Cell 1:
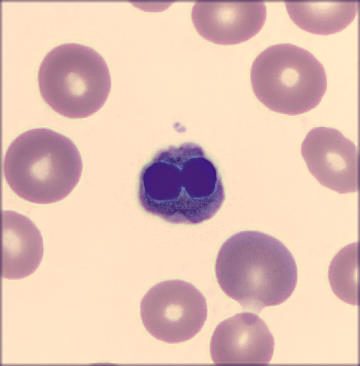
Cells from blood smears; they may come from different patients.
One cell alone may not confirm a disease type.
Erythroblast.
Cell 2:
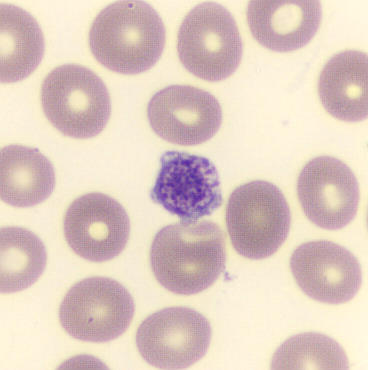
Giant platelet.